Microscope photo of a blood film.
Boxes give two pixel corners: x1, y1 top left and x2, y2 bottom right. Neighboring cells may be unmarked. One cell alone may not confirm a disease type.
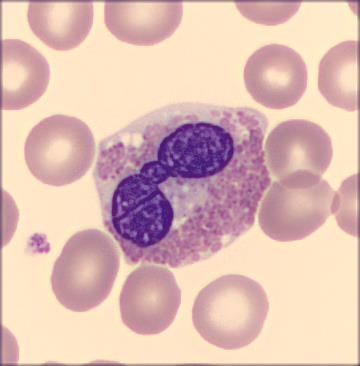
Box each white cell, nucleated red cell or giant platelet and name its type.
Eosinophil: x1=91 y1=98 x2=271 y2=269